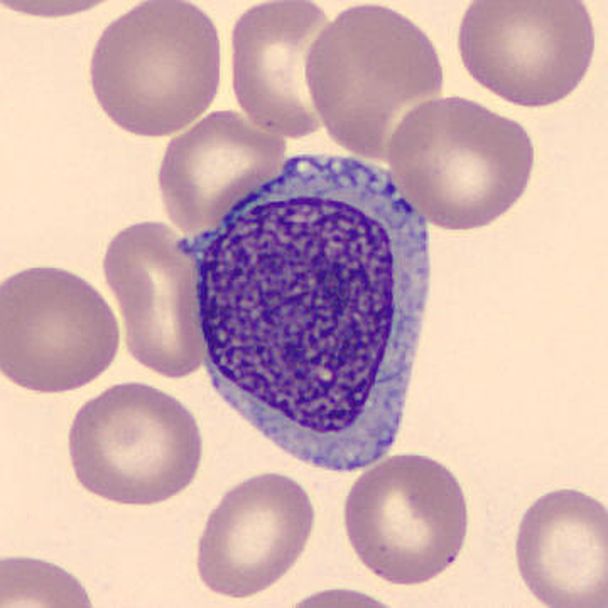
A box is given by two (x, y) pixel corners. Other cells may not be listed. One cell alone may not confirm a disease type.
Stained blood film.
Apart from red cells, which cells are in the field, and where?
Monoblast: (181, 149)-(433, 475)